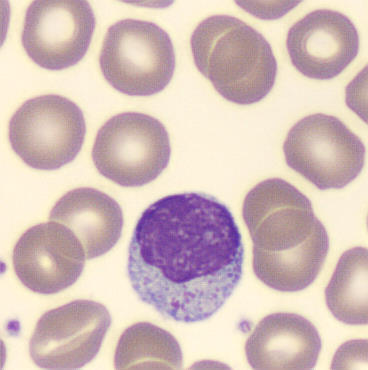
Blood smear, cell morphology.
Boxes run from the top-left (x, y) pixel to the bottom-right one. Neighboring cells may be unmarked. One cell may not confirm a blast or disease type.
Large granular lymphocyte: (125, 188) to (247, 325)